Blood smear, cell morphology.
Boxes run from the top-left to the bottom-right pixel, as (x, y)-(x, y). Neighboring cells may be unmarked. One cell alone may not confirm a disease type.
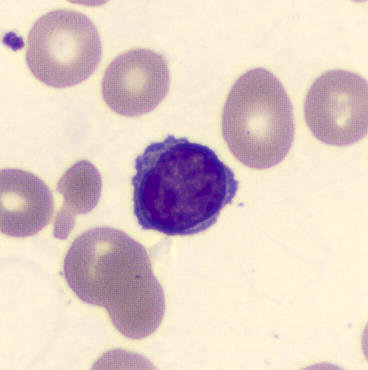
Lymphocyte: (129, 133)-(239, 238)